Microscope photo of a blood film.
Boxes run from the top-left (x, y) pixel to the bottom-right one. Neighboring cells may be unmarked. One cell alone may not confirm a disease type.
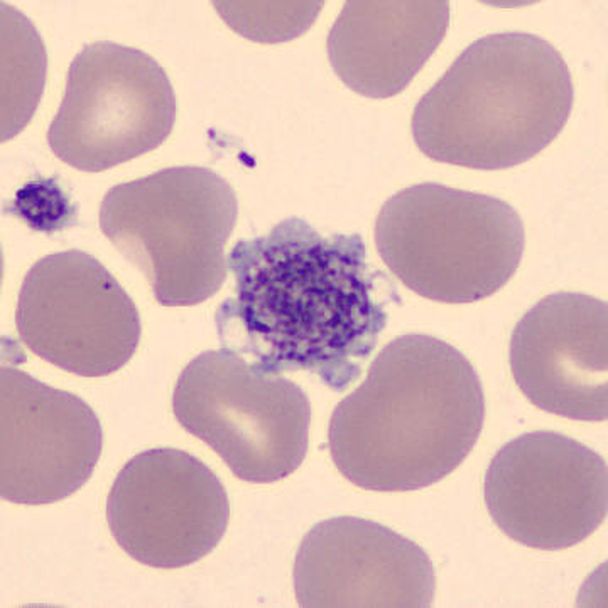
(221, 215) to (387, 382): giant platelet